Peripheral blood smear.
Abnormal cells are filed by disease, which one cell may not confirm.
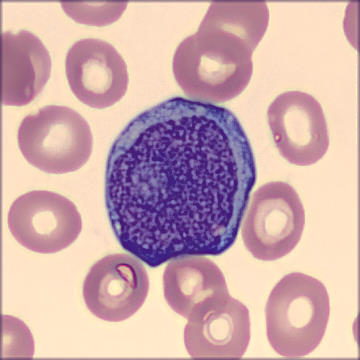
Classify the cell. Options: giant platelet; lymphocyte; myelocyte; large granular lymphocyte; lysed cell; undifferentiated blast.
This is an undifferentiated blast.